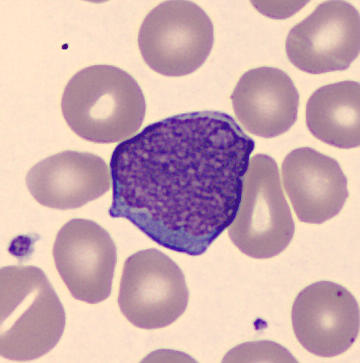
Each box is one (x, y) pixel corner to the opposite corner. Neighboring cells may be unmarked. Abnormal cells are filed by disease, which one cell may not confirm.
Blood smear, cell morphology.
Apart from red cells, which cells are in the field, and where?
Lymphoblast: (108, 109) to (254, 257)